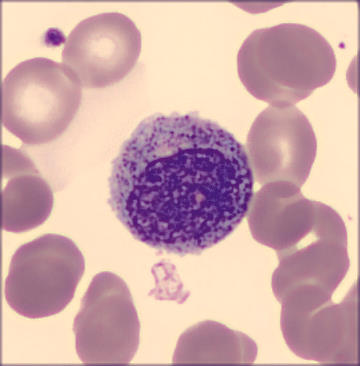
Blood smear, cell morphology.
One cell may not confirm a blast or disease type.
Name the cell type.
This is a myelocyte.